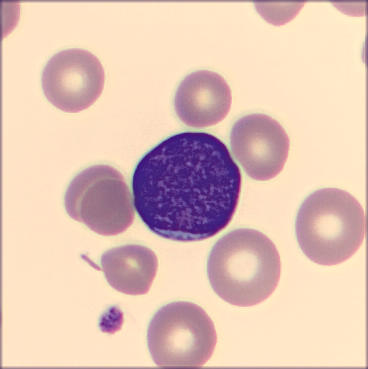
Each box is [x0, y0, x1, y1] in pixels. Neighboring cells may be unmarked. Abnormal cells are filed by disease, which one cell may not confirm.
Blood smear, cell morphology.
Lymphoblast: [129, 129, 242, 243]